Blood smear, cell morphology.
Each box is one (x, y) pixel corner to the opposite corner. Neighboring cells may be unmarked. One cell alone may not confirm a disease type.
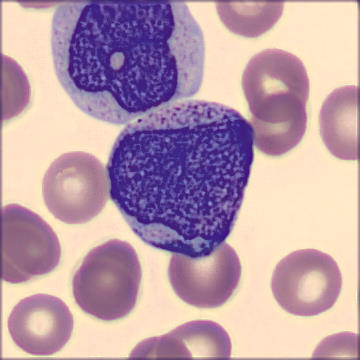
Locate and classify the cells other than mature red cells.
Acute promyelocytic leukemia (AML-M3) cell: (48, 0) to (206, 129)
Acute promyelocytic leukemia (AML-M3) cell: (105, 98) to (256, 257)